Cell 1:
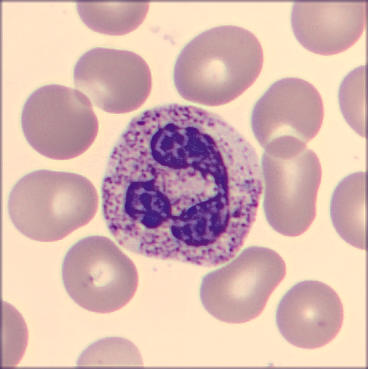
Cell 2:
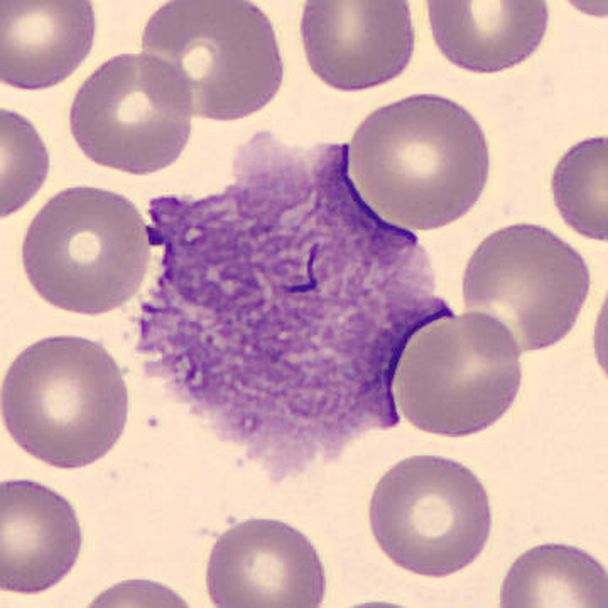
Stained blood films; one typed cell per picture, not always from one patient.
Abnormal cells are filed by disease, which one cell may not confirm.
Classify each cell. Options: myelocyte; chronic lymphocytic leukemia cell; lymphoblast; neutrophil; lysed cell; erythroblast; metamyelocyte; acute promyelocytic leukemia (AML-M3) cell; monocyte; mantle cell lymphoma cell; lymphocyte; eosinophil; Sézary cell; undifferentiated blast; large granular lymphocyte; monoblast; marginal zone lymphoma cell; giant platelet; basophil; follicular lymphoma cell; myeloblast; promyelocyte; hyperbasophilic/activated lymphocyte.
Cell 1: neutrophil
Cell 2: lysed cell